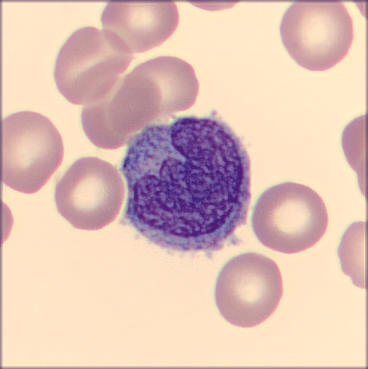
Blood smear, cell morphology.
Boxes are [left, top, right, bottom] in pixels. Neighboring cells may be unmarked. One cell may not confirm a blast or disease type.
[120, 113, 253, 257]: monocyte